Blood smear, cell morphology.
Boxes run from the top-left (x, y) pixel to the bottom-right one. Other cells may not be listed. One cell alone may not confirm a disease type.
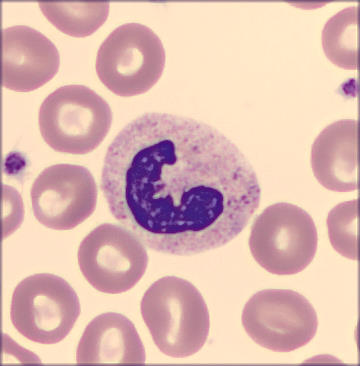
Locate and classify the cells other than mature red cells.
Neutrophil: (99, 110) to (257, 259)